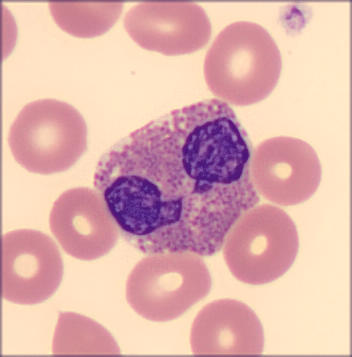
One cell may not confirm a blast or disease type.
Peripheral blood smear.
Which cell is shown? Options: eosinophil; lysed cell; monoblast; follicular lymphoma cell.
The cell is an eosinophil.